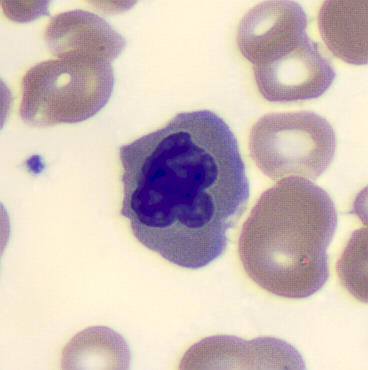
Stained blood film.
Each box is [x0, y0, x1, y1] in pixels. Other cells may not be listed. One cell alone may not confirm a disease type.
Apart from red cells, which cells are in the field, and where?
Erythroblast: [114, 106, 252, 271]